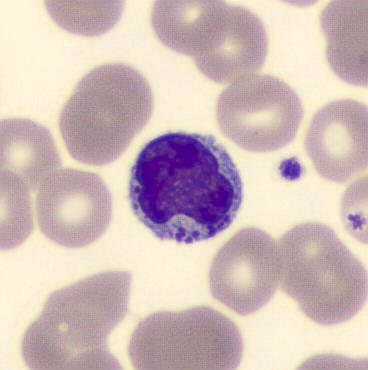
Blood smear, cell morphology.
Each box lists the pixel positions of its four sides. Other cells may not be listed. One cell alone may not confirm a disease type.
Large granular lymphocyte: left=127, top=128, right=244, bottom=246